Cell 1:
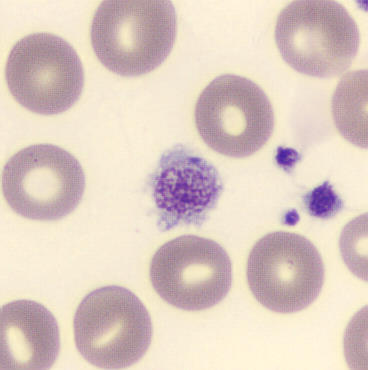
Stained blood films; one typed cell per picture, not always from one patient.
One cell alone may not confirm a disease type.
Giant platelet.
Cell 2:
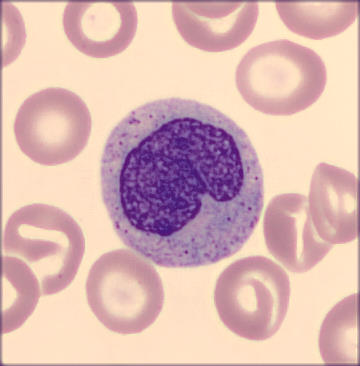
Monocyte.
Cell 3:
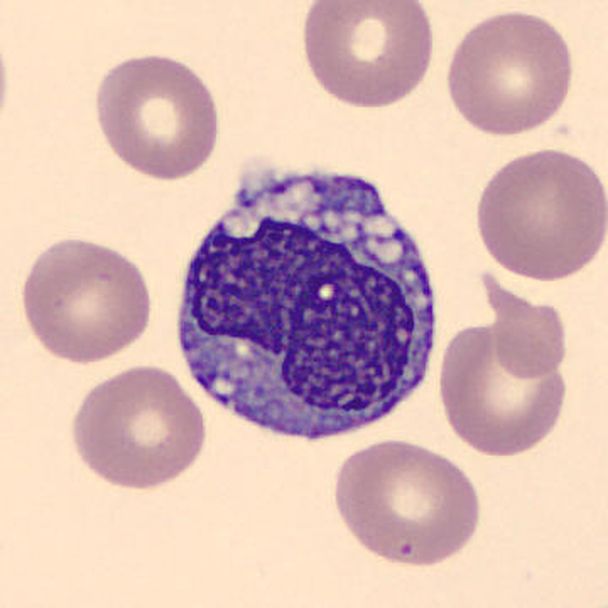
Monocyte.
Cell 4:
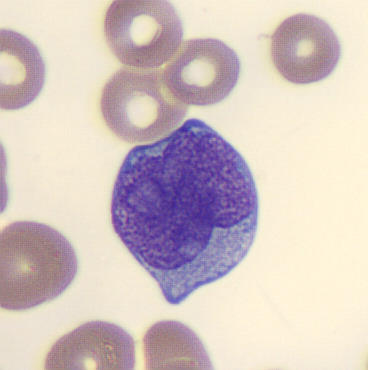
Myeloblast.
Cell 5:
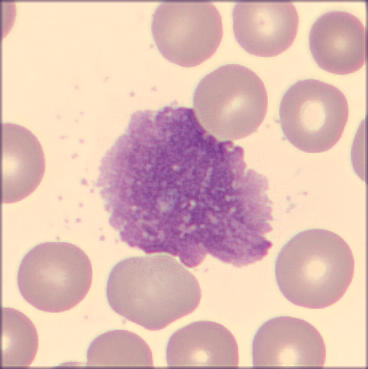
Lysed cell.
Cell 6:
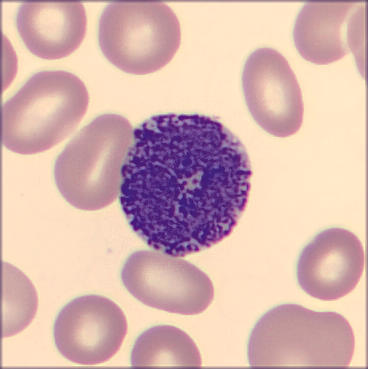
Basophil.
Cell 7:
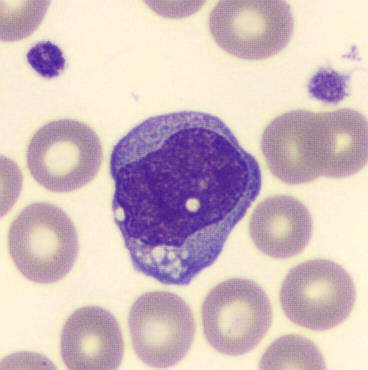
Monocyte.
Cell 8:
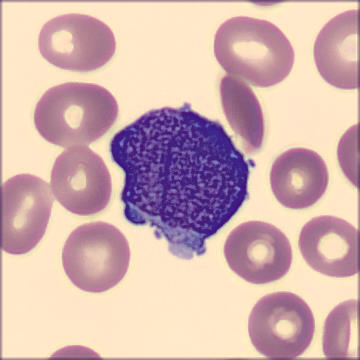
Acute promyelocytic leukemia (AML-M3) cell.